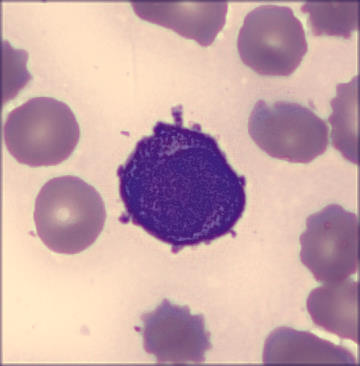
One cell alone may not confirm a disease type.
Microscope photo of a blood film.
This is an acute promyelocytic leukemia (AML-M3) cell.